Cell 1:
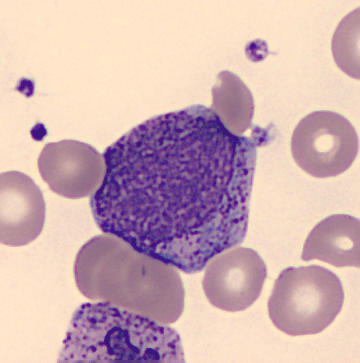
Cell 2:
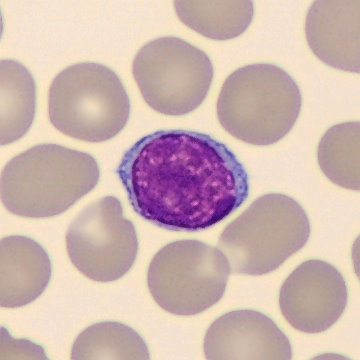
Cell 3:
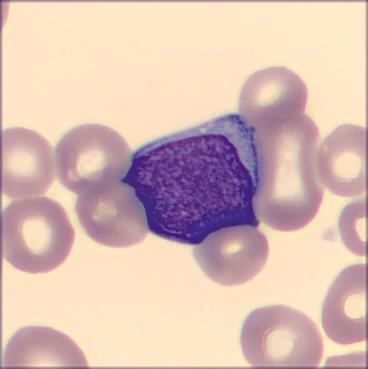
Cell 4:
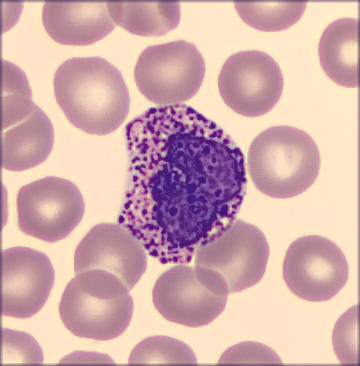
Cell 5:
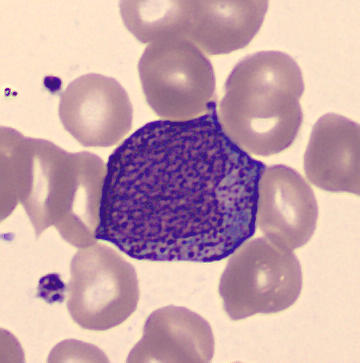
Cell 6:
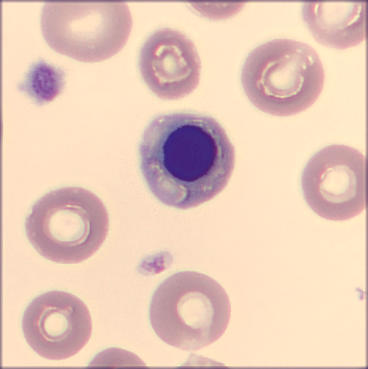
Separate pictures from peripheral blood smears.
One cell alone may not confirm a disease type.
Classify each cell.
Cell 1: promyelocyte
Cell 2: chronic lymphocytic leukemia cell
Cell 3: undifferentiated blast
Cell 4: basophil
Cell 5: promyelocyte
Cell 6: erythroblast